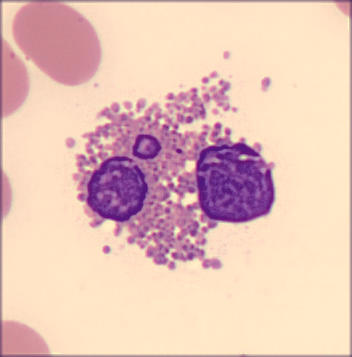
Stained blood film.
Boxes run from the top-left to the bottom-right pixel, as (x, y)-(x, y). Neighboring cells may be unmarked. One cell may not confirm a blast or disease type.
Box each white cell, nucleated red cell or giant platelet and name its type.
Eosinophil: (76, 84)-(270, 269)
Lysed cell: (196, 136)-(279, 225)